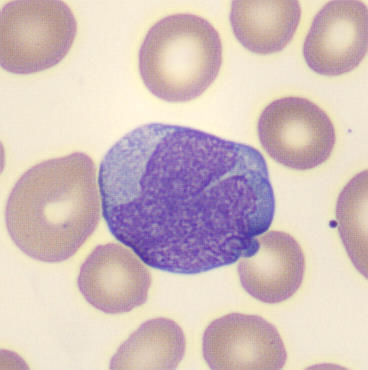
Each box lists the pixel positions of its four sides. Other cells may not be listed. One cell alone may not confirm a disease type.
Peripheral blood smear.
left=94, top=116, right=278, bottom=277: myeloblast